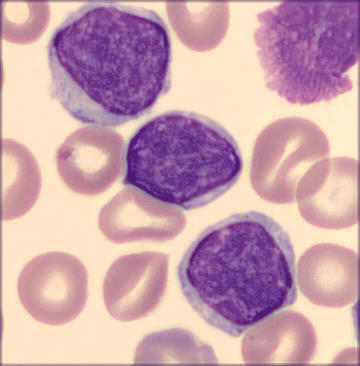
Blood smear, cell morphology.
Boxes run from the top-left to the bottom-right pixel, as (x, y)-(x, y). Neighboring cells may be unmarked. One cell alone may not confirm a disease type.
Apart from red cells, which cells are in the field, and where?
4 cells are marked: chronic lymphocytic leukemia cell (3) and lysed cell (1).
Chronic lymphocytic leukemia cell: (45, 3)-(173, 128)
Chronic lymphocytic leukemia cell: (124, 107)-(240, 211)
Chronic lymphocytic leukemia cell: (177, 211)-(296, 335)
Lysed cell: (251, 0)-(339, 104)